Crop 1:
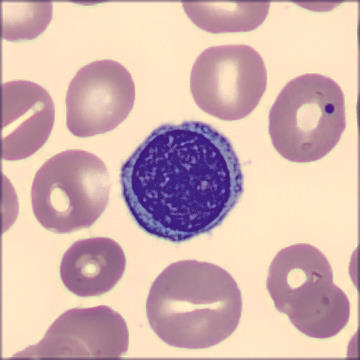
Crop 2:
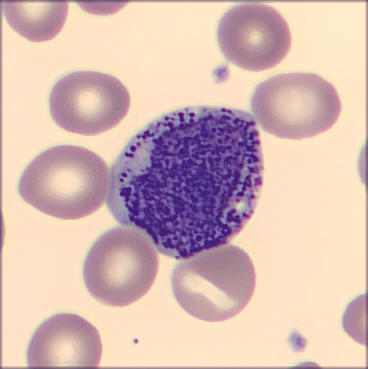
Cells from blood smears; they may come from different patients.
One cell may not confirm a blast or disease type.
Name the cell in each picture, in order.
Crop 1: lymphocyte
Crop 2: myelocyte